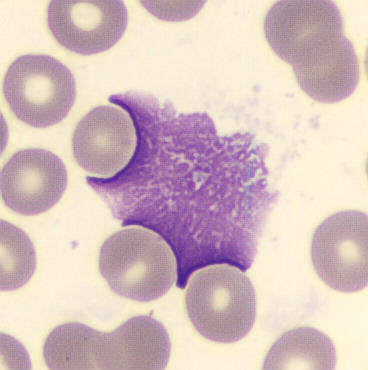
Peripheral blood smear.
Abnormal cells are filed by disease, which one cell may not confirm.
The cell is a lysed cell.